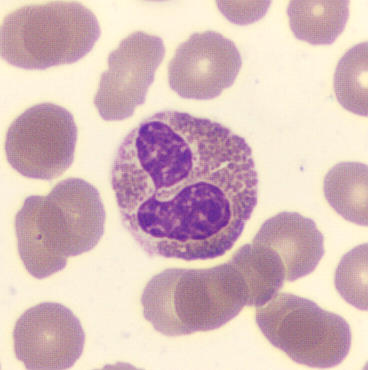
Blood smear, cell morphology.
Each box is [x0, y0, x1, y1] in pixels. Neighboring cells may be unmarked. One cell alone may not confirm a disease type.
Eosinophil: [109, 105, 262, 261]